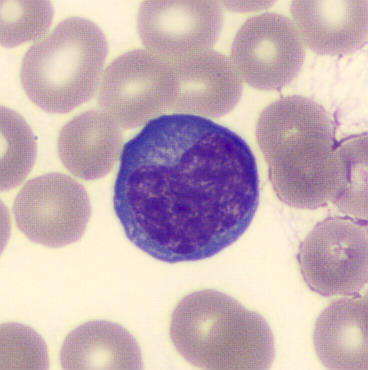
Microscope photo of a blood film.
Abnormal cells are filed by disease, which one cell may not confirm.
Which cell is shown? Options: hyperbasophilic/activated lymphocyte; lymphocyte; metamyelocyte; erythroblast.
Hyperbasophilic/activated lymphocyte.